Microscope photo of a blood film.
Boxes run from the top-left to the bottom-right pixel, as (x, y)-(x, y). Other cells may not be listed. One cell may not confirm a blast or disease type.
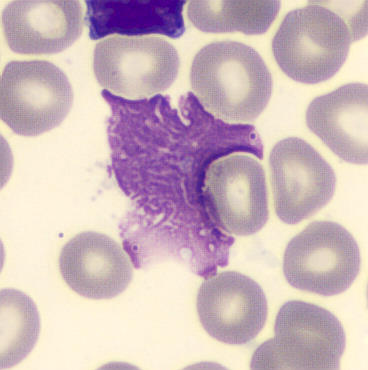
Lysed cell: (102, 87)-(266, 281)